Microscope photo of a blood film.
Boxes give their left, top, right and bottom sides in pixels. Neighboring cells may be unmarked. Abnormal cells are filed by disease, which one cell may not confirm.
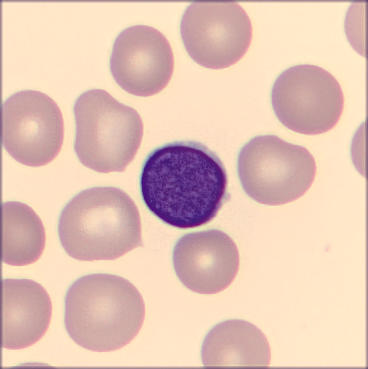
left=138, top=137, right=227, bottom=229: follicular lymphoma cell